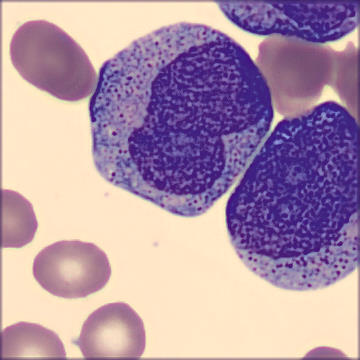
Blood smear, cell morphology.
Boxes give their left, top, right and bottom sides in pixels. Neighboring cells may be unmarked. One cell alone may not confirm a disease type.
Acute promyelocytic leukemia (AML-M3) cell: left=87, top=19, right=271, bottom=219
Acute promyelocytic leukemia (AML-M3) cell: left=224, top=97, right=360, bottom=294